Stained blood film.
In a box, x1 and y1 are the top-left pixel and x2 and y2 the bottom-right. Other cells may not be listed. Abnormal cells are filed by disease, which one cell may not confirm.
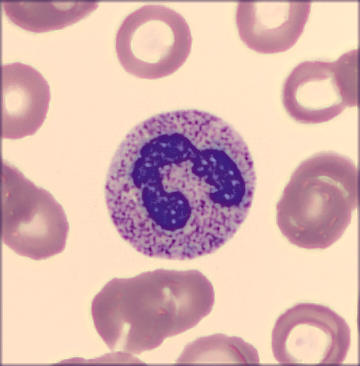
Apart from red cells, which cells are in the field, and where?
Neutrophil: x1=101 y1=107 x2=255 y2=263